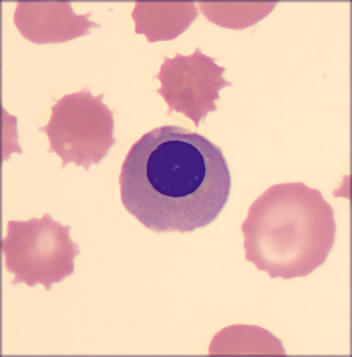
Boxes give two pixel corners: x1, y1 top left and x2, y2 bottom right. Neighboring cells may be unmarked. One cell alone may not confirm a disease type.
Blood smear, cell morphology.
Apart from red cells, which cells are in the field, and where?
Erythroblast: x1=120 y1=122 x2=232 y2=235